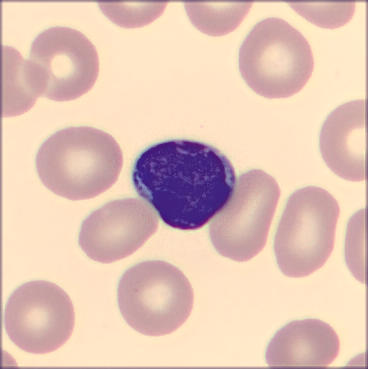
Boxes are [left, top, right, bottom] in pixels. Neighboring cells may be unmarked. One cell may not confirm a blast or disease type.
Blood smear, cell morphology.
Chronic lymphocytic leukemia cell: [130, 135, 236, 229]